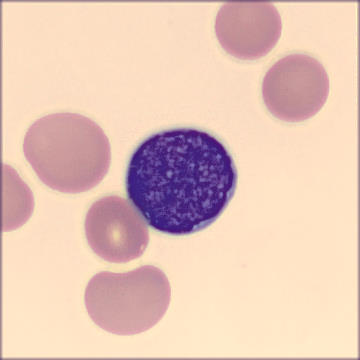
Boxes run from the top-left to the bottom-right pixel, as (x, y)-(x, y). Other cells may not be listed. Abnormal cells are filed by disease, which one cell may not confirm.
Peripheral blood smear.
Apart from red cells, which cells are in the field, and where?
Lymphoblast: (124, 123)-(238, 235)